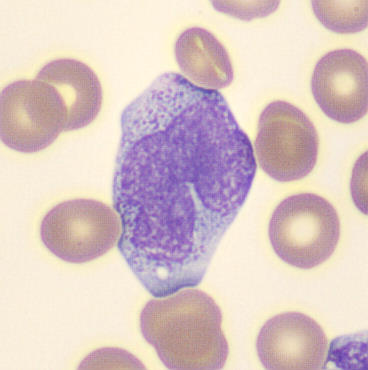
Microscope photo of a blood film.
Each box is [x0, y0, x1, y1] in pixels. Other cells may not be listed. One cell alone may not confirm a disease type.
Monocyte: [105, 64, 261, 298]